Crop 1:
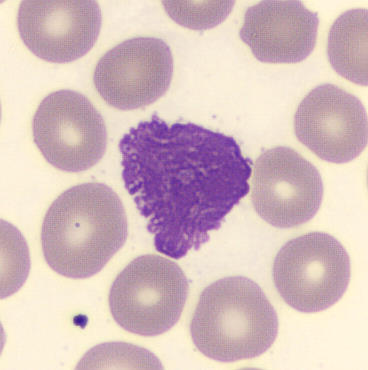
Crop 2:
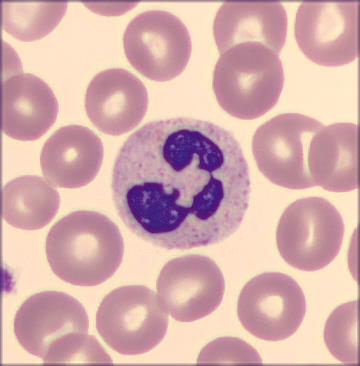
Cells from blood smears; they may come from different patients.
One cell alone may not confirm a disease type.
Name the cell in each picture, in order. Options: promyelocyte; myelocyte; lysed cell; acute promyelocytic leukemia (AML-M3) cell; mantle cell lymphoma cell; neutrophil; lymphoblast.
Crop 1: lysed cell
Crop 2: neutrophil